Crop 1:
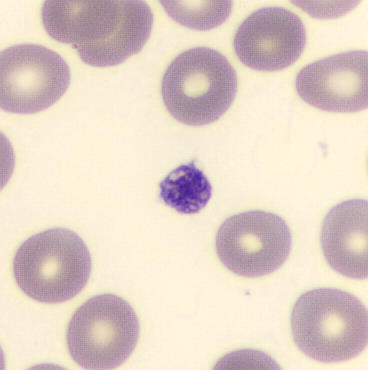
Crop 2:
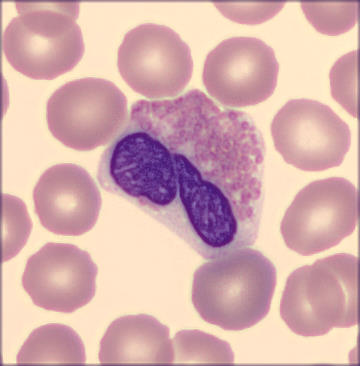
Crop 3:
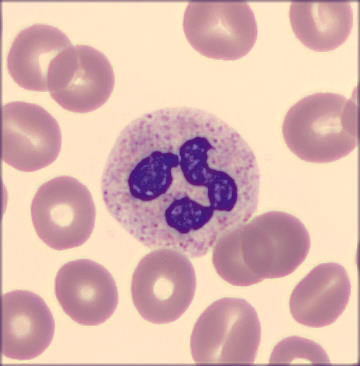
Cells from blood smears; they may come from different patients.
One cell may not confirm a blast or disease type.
Crop 1: giant platelet
Crop 2: eosinophil
Crop 3: neutrophil